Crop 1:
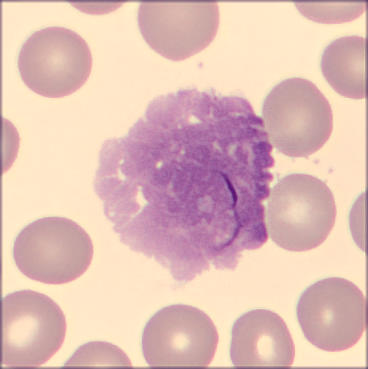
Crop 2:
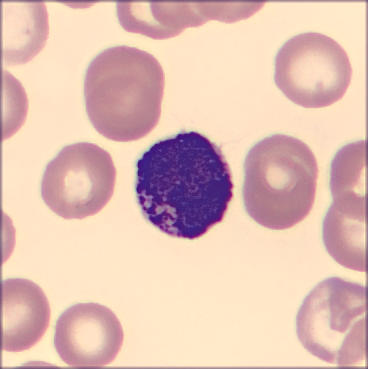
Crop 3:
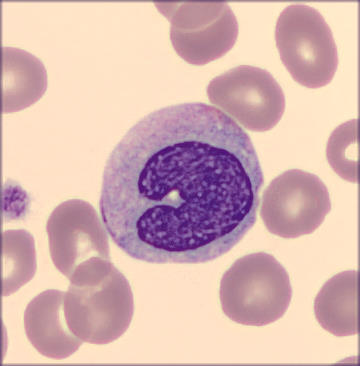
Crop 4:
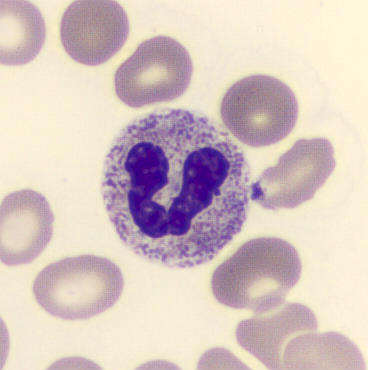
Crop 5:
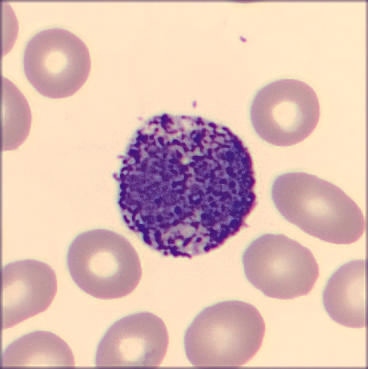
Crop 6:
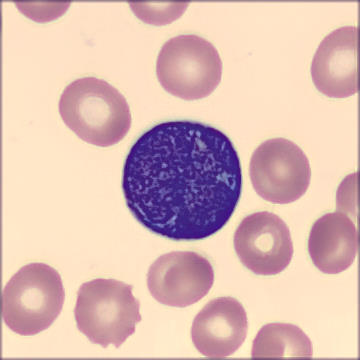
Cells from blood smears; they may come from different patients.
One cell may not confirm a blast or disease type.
Crop 1: lysed cell
Crop 2: basophil
Crop 3: monocyte
Crop 4: neutrophil
Crop 5: basophil
Crop 6: acute promyelocytic leukemia (AML-M3) cell